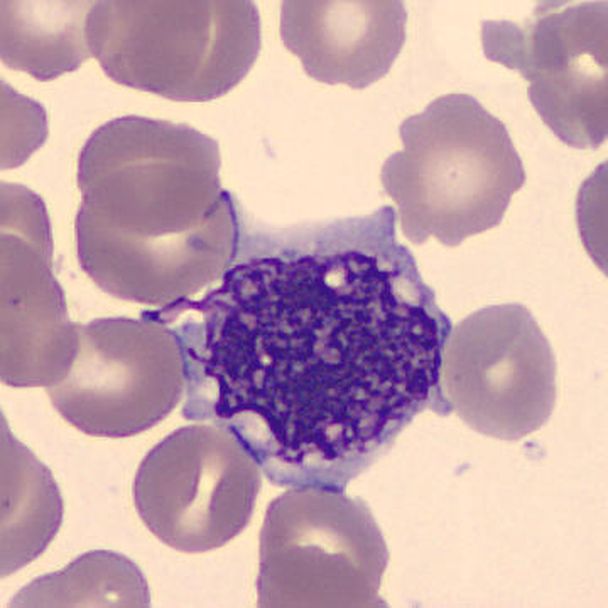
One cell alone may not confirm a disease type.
Peripheral blood smear.
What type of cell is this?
The cell is a monocyte.